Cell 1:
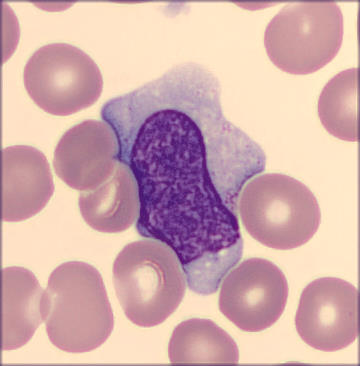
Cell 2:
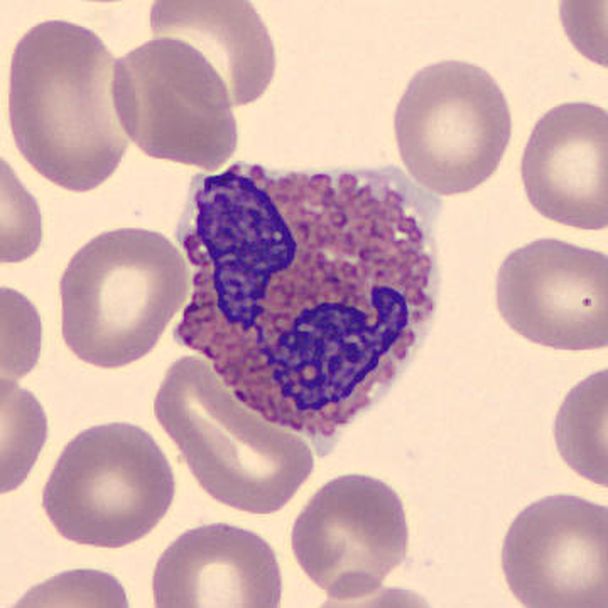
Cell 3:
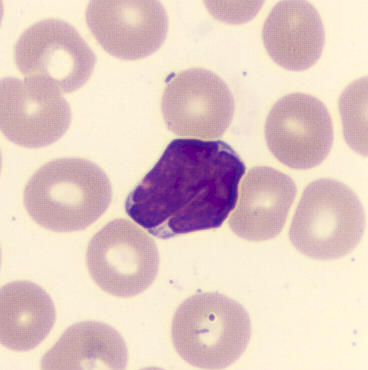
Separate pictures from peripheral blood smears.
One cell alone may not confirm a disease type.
Cell 1: hyperbasophilic/activated lymphocyte
Cell 2: eosinophil
Cell 3: follicular lymphoma cell